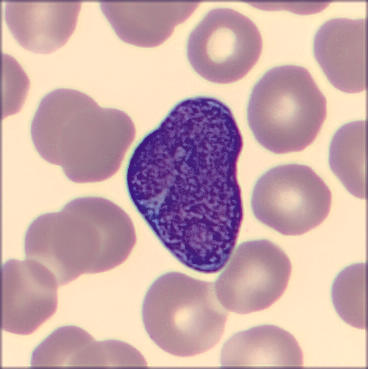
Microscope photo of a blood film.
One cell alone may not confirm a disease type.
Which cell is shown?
Myeloblast.